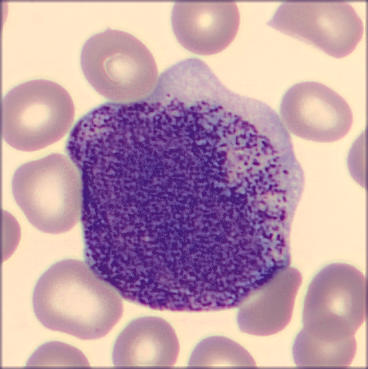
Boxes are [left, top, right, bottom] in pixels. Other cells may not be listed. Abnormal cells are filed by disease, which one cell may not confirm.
Microscope photo of a blood film.
[72, 66, 306, 315]: promyelocyte